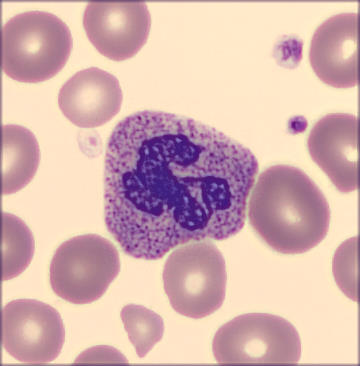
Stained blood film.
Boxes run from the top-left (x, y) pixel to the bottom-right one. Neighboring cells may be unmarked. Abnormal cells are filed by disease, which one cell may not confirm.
Neutrophil: (100, 107) to (256, 263)